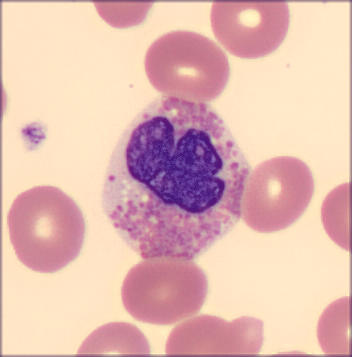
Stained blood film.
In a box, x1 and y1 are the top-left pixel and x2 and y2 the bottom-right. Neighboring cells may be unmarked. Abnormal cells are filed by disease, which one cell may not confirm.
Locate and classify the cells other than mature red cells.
Eosinophil: x1=99 y1=95 x2=249 y2=263